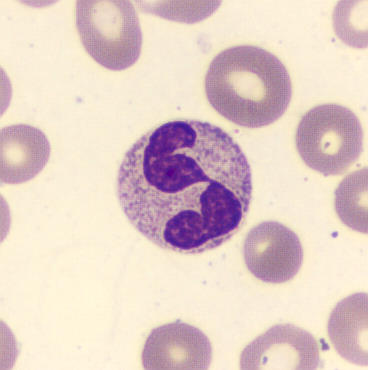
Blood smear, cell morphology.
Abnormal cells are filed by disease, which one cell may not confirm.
This is a neutrophil.